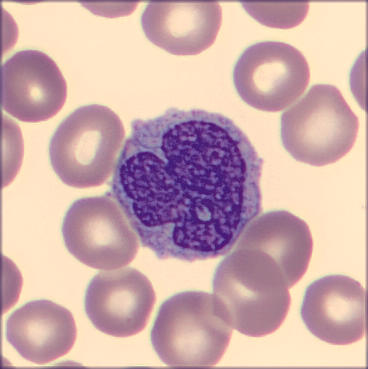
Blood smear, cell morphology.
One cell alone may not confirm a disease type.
The cell is a monocyte.